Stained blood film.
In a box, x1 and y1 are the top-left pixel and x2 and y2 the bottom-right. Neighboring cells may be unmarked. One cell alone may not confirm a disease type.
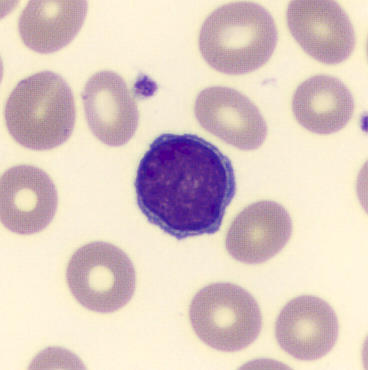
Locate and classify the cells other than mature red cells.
Lymphocyte: x1=132 y1=129 x2=238 y2=240